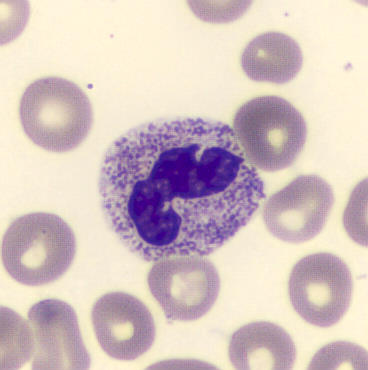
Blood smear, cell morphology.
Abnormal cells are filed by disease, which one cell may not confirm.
Neutrophil.